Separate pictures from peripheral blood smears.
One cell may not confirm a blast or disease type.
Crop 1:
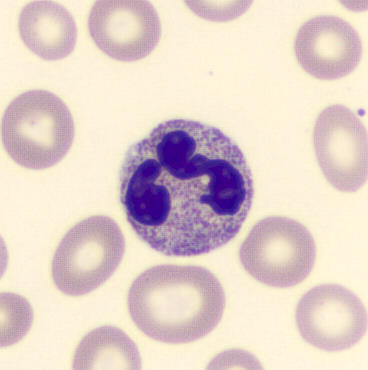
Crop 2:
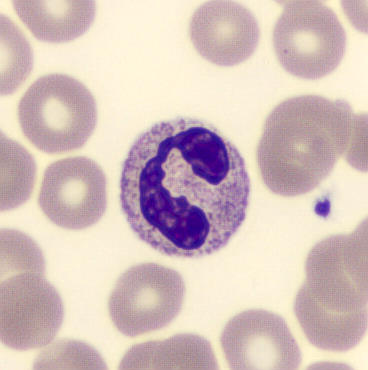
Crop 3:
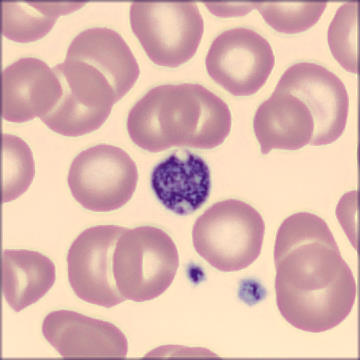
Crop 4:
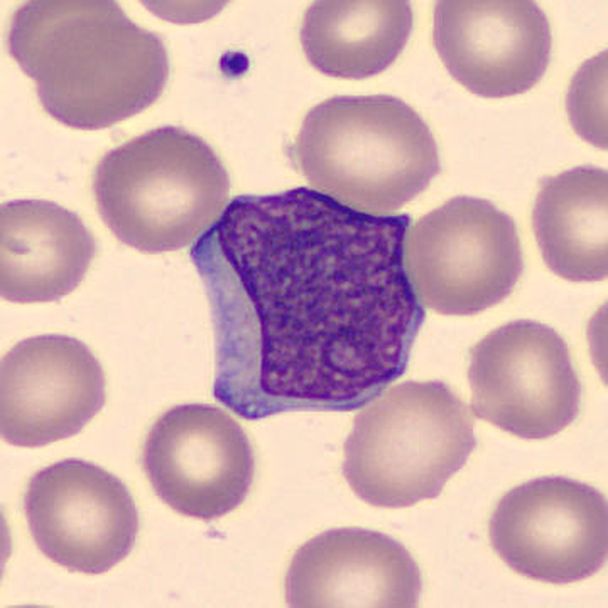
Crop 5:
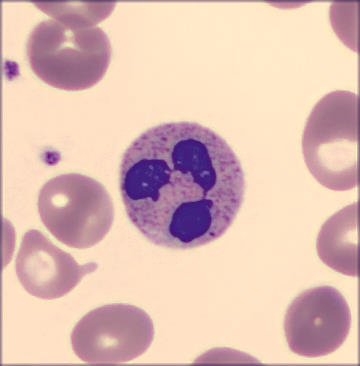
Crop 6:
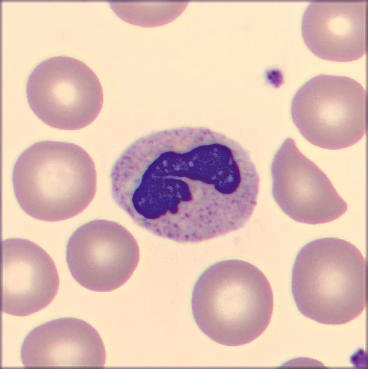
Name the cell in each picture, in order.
Crop 1: neutrophil
Crop 2: neutrophil
Crop 3: giant platelet
Crop 4: myeloblast
Crop 5: neutrophil
Crop 6: neutrophil